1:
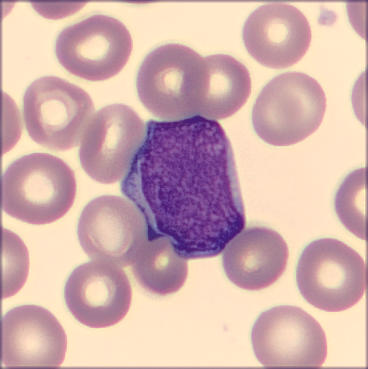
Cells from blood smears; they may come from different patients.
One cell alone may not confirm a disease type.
Undifferentiated blast.
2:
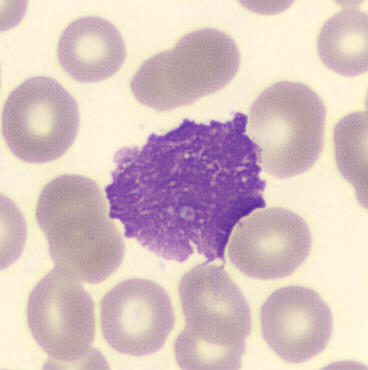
Lysed cell.
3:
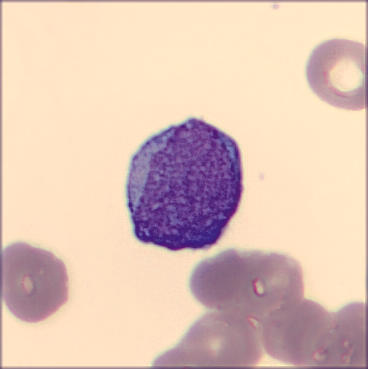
Myeloblast.